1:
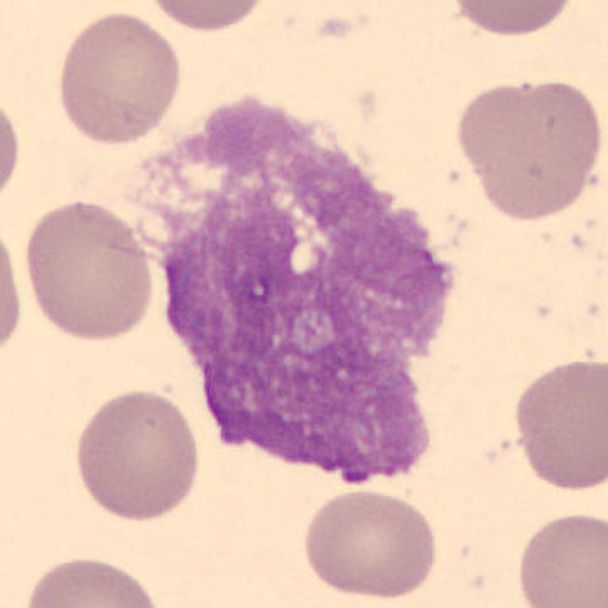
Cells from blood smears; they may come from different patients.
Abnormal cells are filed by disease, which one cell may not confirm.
Lysed cell.
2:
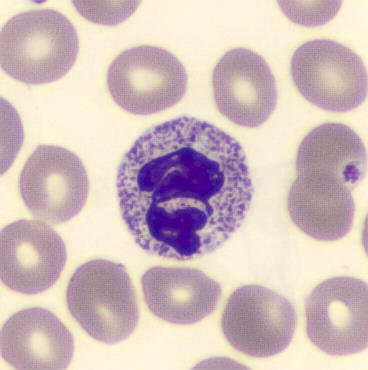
Neutrophil.
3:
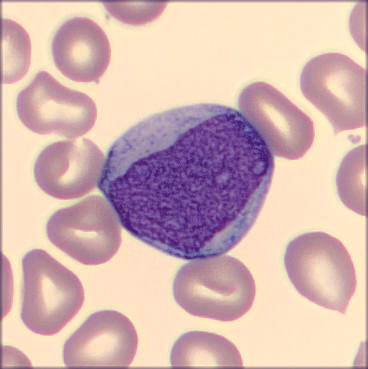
Monoblast.
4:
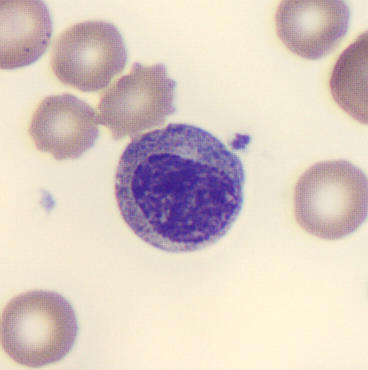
Myelocyte.
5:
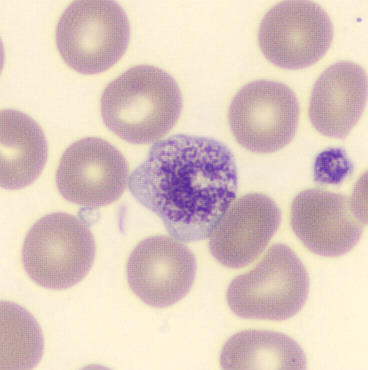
Giant platelet.
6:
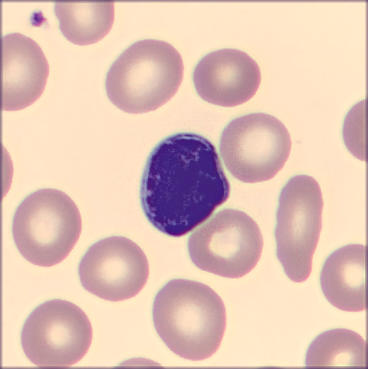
Chronic lymphocytic leukemia cell.